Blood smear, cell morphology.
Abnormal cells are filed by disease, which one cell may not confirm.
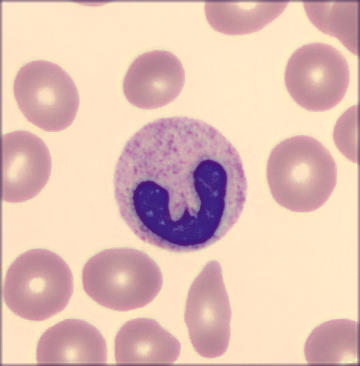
This is a neutrophil.